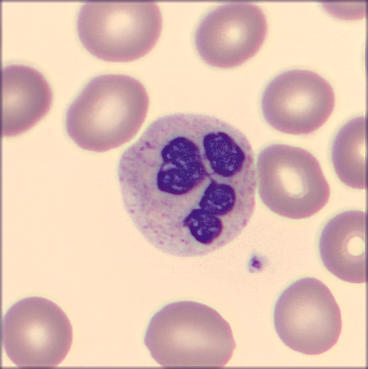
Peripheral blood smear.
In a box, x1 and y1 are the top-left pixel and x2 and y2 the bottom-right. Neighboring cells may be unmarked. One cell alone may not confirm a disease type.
Neutrophil: x1=116 y1=111 x2=259 y2=261